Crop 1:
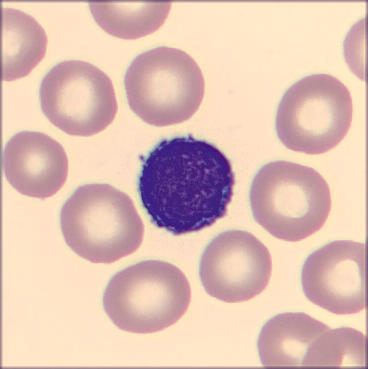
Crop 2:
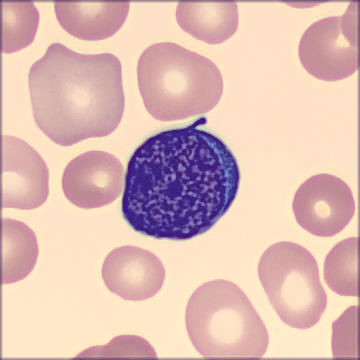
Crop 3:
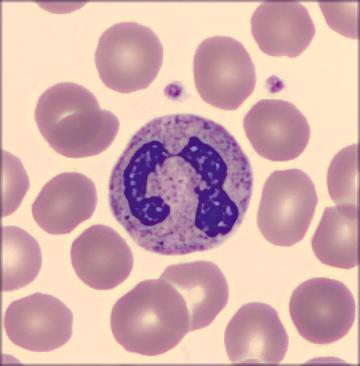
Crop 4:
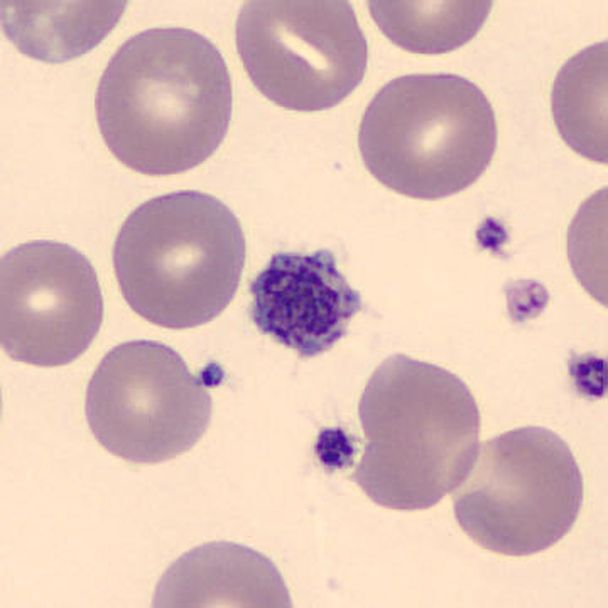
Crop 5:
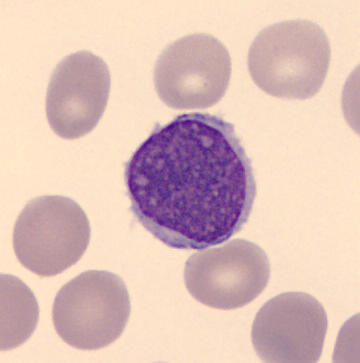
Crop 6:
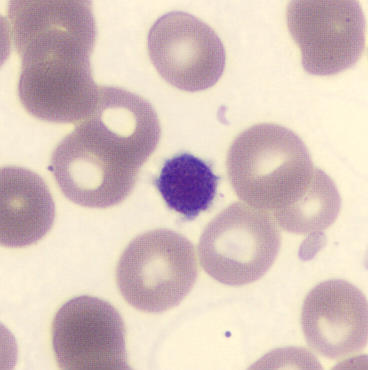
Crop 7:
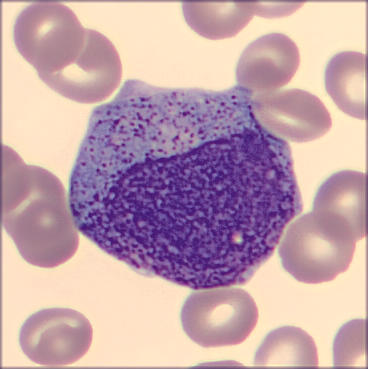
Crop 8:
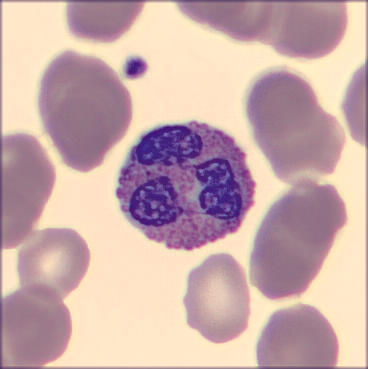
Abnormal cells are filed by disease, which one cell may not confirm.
Cells from blood smears; they may come from different patients.
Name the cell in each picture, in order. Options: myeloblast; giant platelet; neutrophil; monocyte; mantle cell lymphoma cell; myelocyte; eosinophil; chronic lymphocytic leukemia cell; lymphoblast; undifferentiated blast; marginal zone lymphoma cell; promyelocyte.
Crop 1: chronic lymphocytic leukemia cell
Crop 2: lymphoblast
Crop 3: neutrophil
Crop 4: giant platelet
Crop 5: mantle cell lymphoma cell
Crop 6: giant platelet
Crop 7: promyelocyte
Crop 8: eosinophil